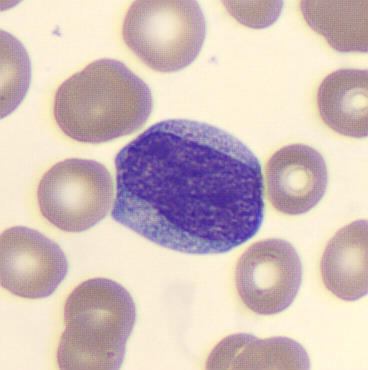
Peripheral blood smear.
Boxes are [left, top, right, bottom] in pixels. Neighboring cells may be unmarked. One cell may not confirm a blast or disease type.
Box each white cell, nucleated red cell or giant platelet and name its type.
Myeloblast: [108, 115, 269, 259]